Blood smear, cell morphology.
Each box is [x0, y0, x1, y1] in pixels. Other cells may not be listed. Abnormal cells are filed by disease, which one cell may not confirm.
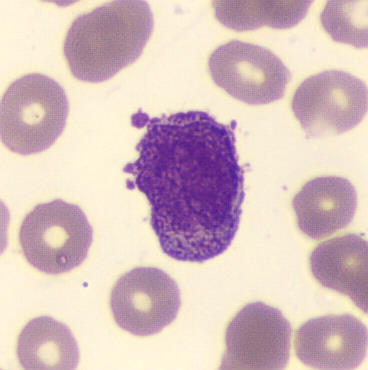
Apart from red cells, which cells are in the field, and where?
Acute promyelocytic leukemia (AML-M3) cell: [128, 107, 249, 266]